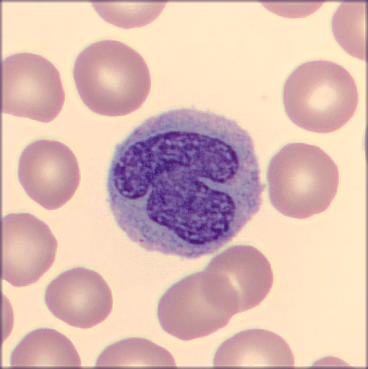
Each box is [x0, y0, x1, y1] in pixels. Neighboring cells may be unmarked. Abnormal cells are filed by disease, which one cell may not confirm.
Peripheral blood smear.
Monocyte: [104, 105, 262, 259]